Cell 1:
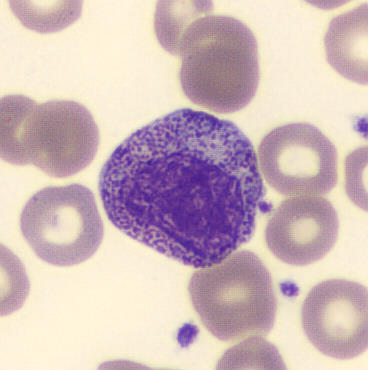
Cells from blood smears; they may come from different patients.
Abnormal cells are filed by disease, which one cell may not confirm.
Promyelocyte.
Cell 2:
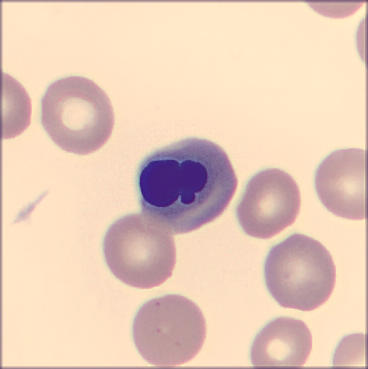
Erythroblast.